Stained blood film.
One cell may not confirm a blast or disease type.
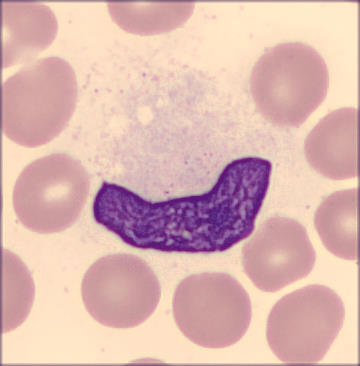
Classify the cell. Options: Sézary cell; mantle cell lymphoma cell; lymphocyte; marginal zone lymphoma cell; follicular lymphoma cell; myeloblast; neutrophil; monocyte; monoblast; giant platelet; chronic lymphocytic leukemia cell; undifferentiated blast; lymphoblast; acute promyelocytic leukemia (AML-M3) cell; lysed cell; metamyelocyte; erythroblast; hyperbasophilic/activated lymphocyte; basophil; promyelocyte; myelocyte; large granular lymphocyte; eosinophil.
Lysed cell.